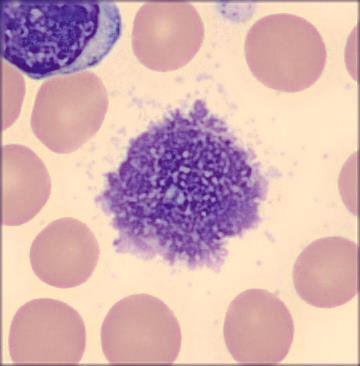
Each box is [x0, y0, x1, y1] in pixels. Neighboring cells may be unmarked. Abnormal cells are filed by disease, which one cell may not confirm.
Peripheral blood smear.
[95, 100, 266, 274]: lysed cell